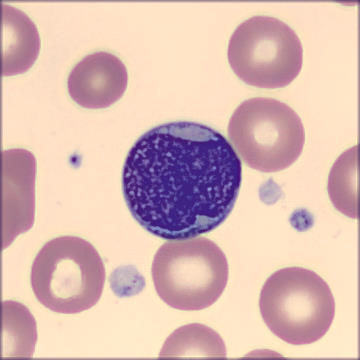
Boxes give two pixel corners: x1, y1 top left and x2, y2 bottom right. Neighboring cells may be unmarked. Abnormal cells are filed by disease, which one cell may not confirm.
Stained blood film.
Undifferentiated blast: x1=120 y1=118 x2=243 y2=239